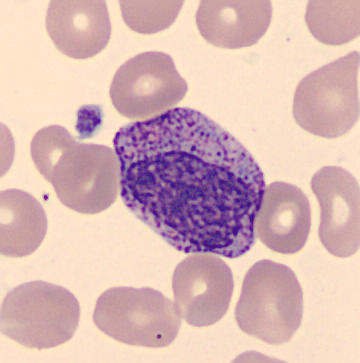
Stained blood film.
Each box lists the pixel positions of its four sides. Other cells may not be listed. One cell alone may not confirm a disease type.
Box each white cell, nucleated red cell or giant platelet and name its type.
Myelocyte: left=112, top=104, right=266, bottom=260